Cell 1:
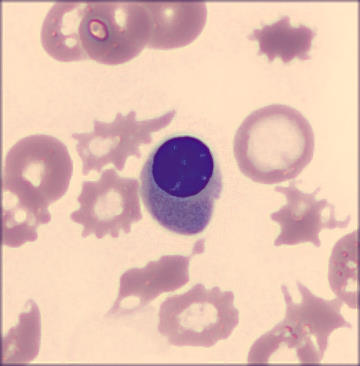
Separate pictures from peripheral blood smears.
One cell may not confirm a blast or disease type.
Erythroblast.
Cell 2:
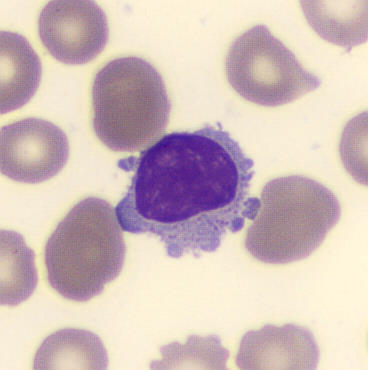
Lymphocyte.
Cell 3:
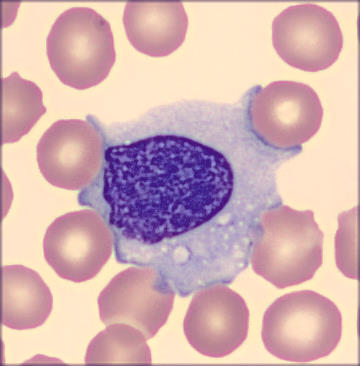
Marginal zone lymphoma cell.
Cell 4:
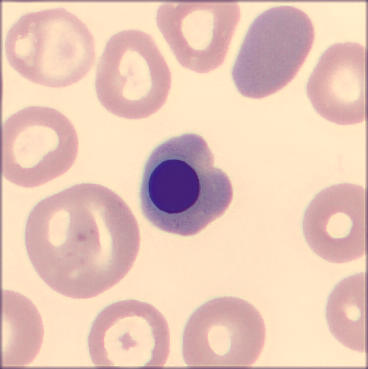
Erythroblast.
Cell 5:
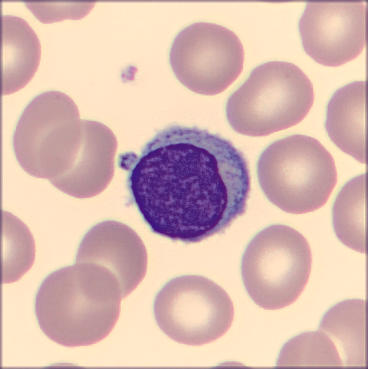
Lymphocyte.
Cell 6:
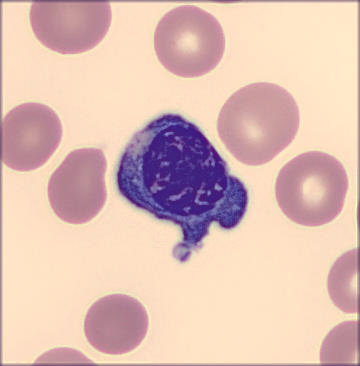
Erythroblast.